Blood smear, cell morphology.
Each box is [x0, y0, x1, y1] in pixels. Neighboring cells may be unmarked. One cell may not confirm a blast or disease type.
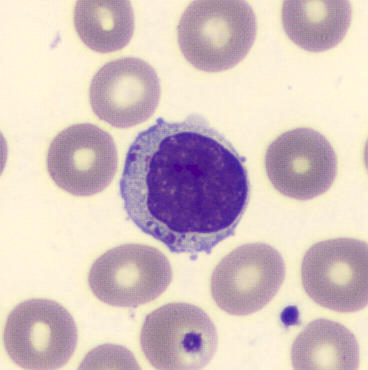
[118, 111, 253, 255]: large granular lymphocyte